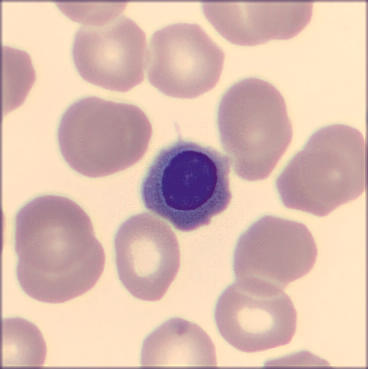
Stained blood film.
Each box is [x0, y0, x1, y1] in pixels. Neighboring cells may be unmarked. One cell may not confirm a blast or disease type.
[139, 138, 233, 231]: erythroblast